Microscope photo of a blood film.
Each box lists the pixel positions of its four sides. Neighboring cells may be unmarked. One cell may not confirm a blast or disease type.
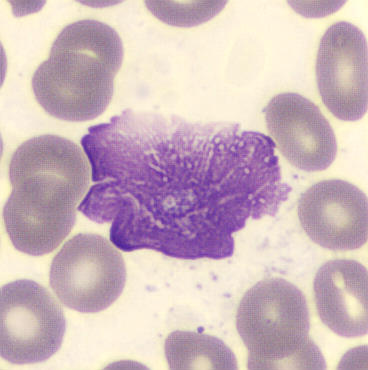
Lysed cell: left=76, top=104, right=290, bottom=261